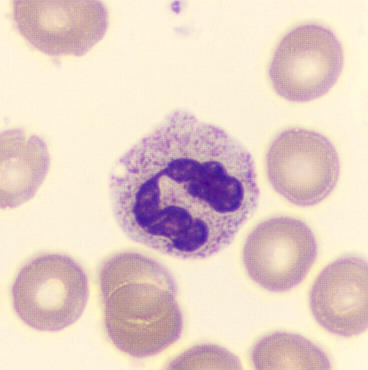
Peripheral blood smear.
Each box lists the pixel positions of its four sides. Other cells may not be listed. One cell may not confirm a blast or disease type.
Neutrophil: left=105, top=111, right=259, bottom=264